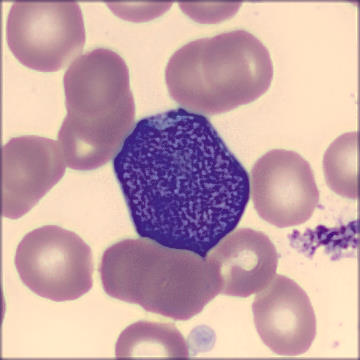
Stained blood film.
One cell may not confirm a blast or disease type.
Undifferentiated blast.